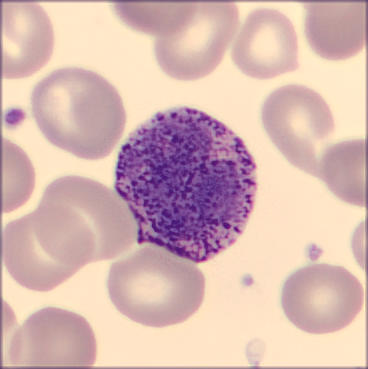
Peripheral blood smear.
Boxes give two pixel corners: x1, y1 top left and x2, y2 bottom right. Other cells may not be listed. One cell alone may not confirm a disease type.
Basophil: x1=114 y1=104 x2=257 y2=262